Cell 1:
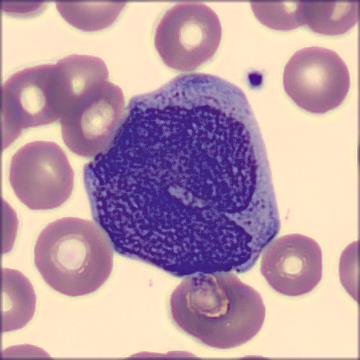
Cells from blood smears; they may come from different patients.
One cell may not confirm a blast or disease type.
Acute promyelocytic leukemia (AML-M3) cell.
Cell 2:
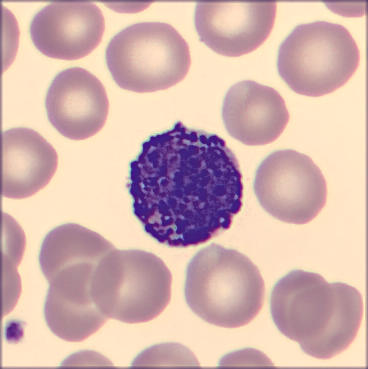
Basophil.
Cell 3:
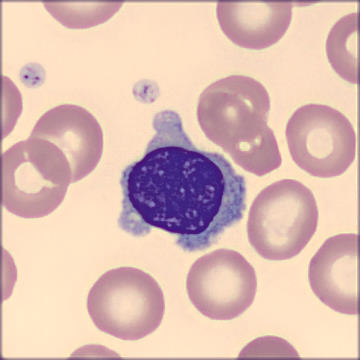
Large granular lymphocyte.